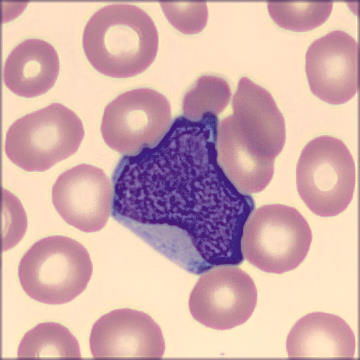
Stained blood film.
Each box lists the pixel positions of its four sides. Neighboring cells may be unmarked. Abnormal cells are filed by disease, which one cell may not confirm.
left=108, top=110, right=255, bottom=275: undifferentiated blast